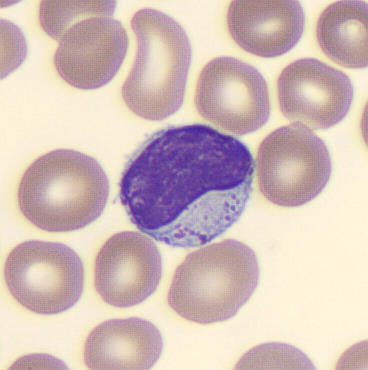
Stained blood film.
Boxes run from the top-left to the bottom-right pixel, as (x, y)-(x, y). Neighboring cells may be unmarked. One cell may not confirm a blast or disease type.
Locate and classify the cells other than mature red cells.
Large granular lymphocyte: (117, 120)-(259, 251)